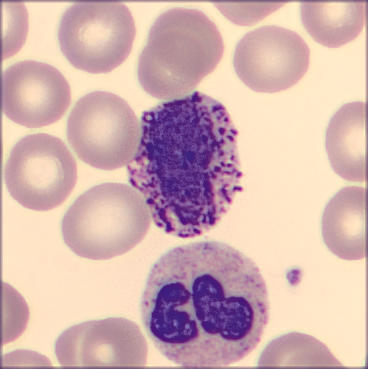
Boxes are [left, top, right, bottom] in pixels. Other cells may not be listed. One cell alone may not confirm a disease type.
Peripheral blood smear.
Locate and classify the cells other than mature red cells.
Basophil: [126, 88, 243, 240]
Neutrophil: [141, 238, 270, 369]